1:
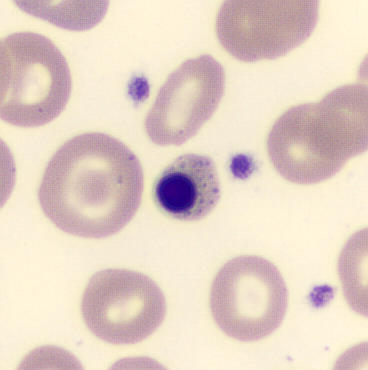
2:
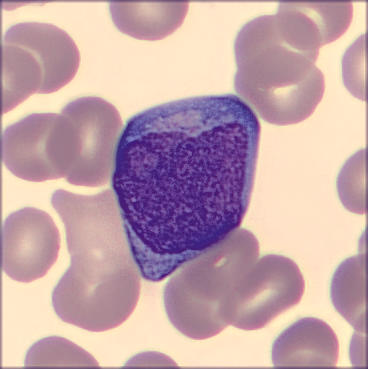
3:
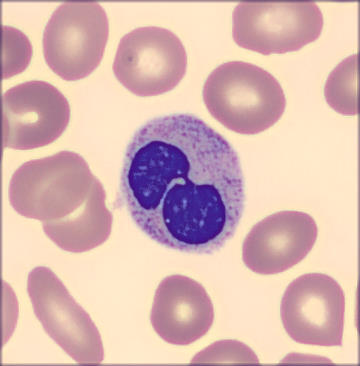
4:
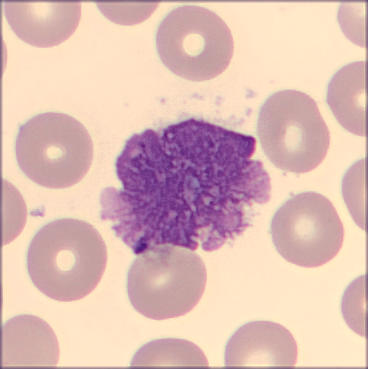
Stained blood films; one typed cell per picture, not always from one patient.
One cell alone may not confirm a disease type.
1: erythroblast
2: myeloblast
3: neutrophil
4: lysed cell